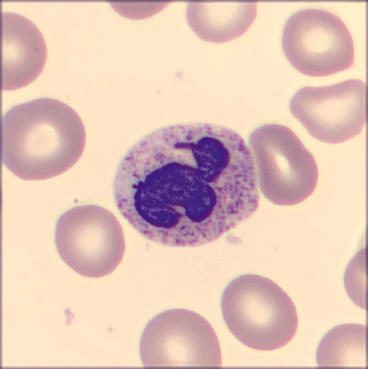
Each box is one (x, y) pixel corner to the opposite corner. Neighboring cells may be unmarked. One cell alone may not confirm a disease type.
Microscope photo of a blood film.
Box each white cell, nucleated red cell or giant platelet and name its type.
Neutrophil: (112, 120) to (259, 250)